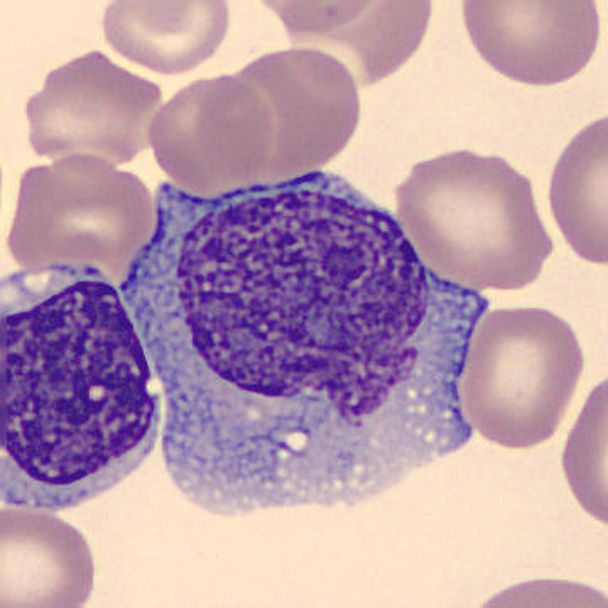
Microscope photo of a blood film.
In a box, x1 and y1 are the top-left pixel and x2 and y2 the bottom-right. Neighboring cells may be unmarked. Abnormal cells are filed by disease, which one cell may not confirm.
Monoblast: x1=123 y1=162 x2=487 y2=517